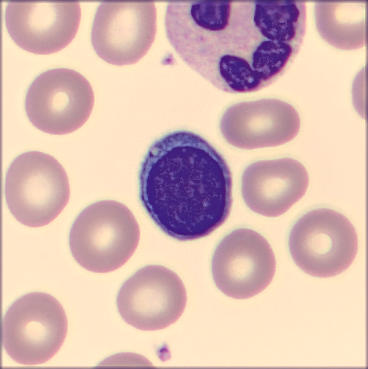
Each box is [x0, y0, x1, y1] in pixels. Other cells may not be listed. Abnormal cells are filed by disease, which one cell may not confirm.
Stained blood film.
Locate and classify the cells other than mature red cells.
Chronic lymphocytic leukemia cell: [136, 127, 232, 240]
Neutrophil: [156, 0, 318, 96]